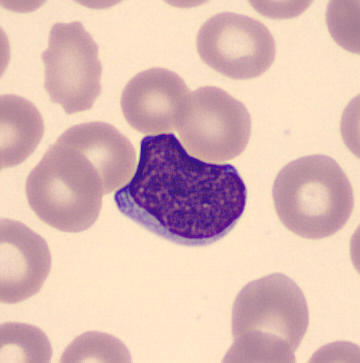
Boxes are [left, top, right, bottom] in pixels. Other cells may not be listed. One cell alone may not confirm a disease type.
Microscope photo of a blood film.
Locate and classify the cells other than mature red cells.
Chronic lymphocytic leukemia cell: [113, 131, 248, 248]